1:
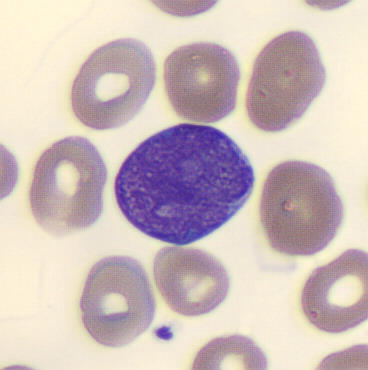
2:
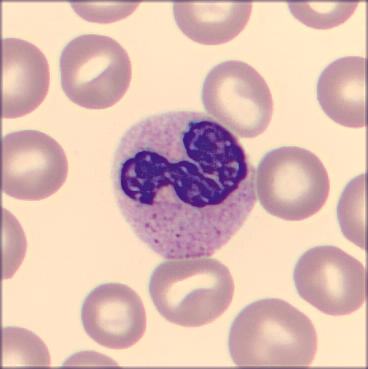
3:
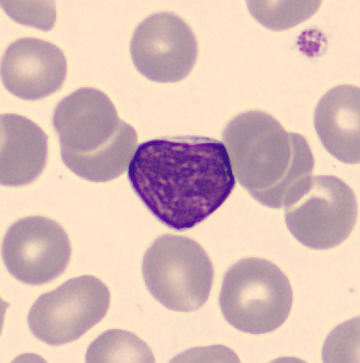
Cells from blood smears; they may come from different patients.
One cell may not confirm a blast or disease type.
1: undifferentiated blast
2: neutrophil
3: follicular lymphoma cell